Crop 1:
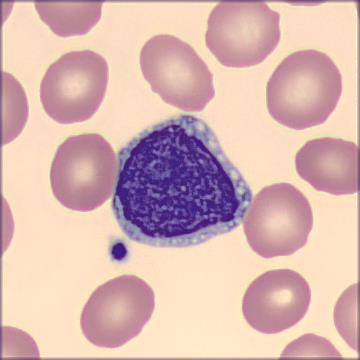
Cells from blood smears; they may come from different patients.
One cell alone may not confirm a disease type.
Chronic lymphocytic leukemia cell.
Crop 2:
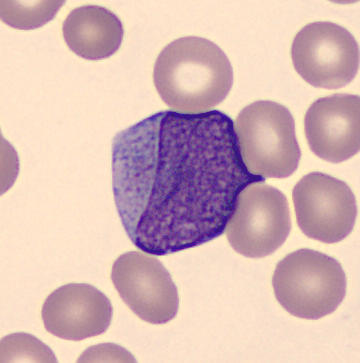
Myeloblast.
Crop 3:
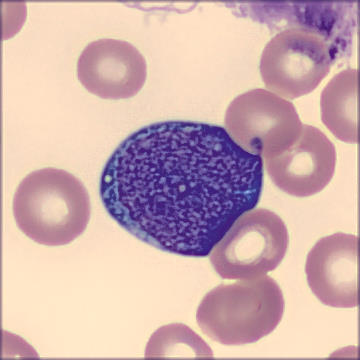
Undifferentiated blast.
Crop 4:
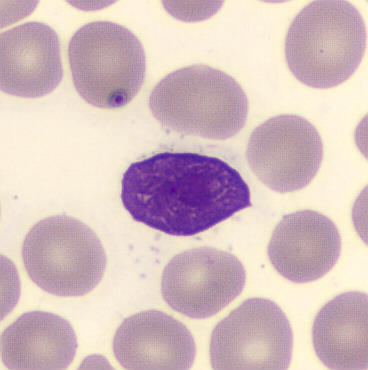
Lysed cell.
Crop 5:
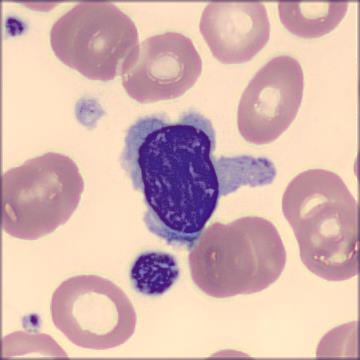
Large granular lymphocyte.
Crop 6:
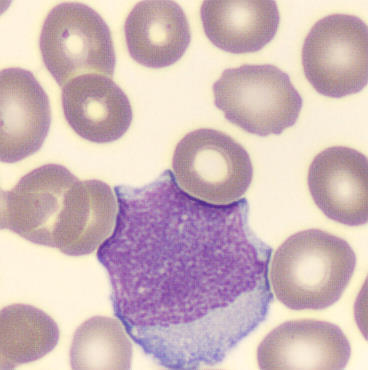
Undifferentiated blast.
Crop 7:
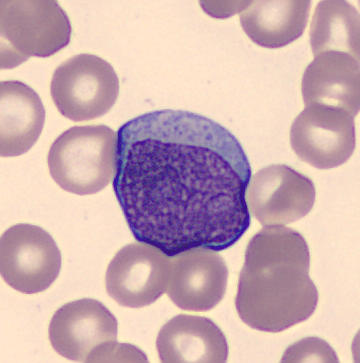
Myeloblast.
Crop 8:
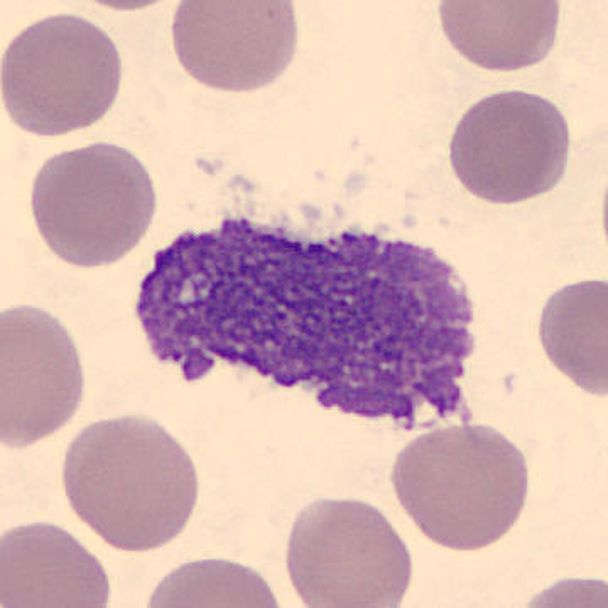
Lysed cell.